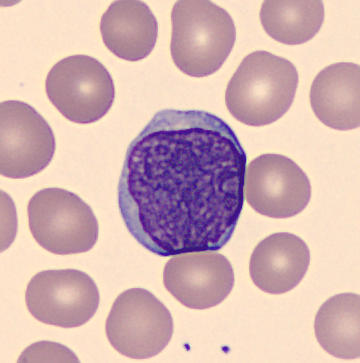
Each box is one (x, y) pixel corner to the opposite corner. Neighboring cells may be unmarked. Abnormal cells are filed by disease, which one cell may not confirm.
Blood smear, cell morphology.
Lymphoblast: (116, 105) to (248, 256)